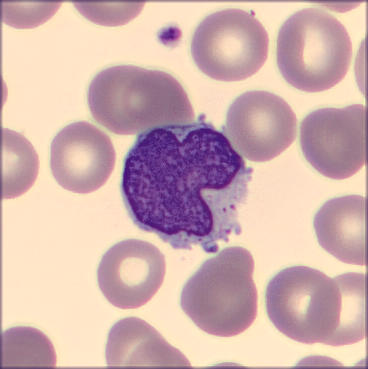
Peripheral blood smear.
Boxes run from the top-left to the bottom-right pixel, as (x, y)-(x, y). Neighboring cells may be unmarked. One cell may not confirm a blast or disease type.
Large granular lymphocyte: (119, 118)-(253, 252)